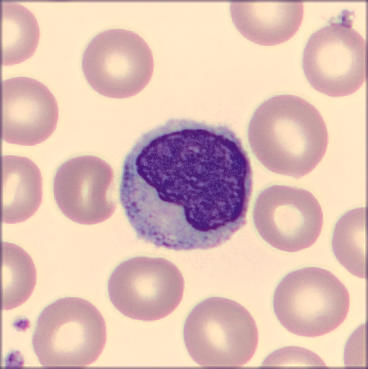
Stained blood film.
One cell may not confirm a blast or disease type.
Large granular lymphocyte.